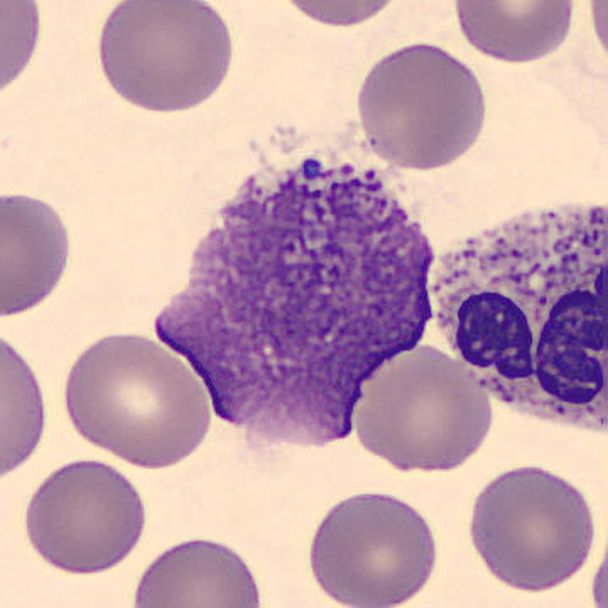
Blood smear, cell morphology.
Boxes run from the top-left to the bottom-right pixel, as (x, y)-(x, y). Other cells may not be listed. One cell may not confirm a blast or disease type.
Lysed cell: (159, 152)-(436, 450)